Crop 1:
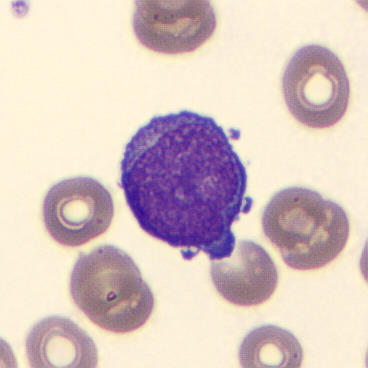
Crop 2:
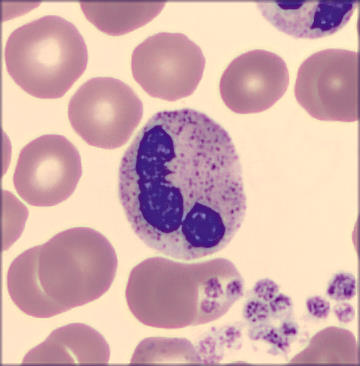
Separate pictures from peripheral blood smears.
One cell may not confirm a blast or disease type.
Crop 1: acute promyelocytic leukemia (AML-M3) cell
Crop 2: neutrophil